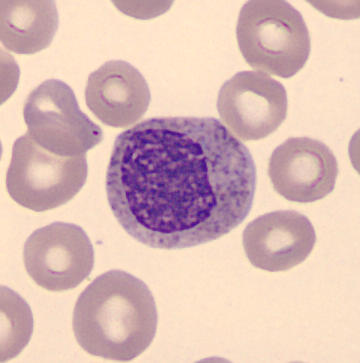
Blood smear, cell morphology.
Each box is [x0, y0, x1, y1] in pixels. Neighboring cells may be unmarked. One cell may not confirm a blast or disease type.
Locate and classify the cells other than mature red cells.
Myelocyte: [100, 112, 255, 252]